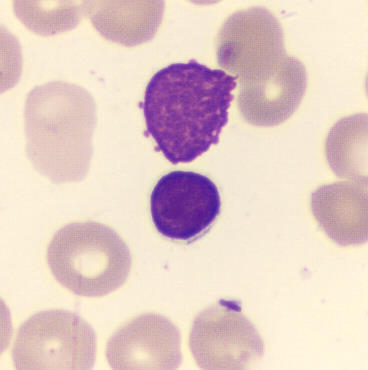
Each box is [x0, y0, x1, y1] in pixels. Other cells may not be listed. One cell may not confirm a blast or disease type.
Blood smear, cell morphology.
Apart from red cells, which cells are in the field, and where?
Lysed cell: [127, 41, 234, 145]
Follicular lymphoma cell: [147, 169, 225, 243]